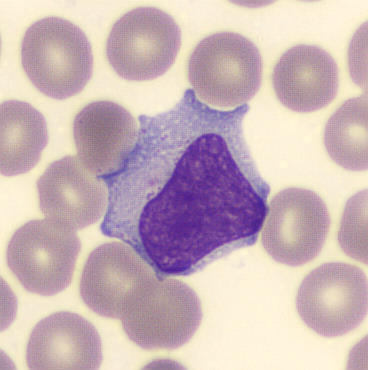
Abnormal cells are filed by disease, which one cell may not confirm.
Stained blood film.
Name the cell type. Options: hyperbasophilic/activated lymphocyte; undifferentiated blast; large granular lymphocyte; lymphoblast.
Hyperbasophilic/activated lymphocyte.